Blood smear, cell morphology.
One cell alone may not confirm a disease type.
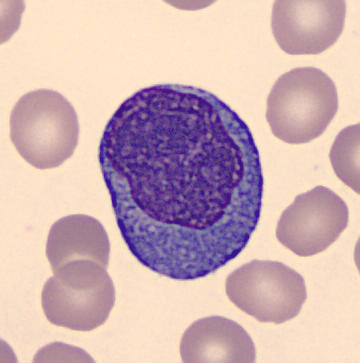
The cell is a hyperbasophilic/activated lymphocyte.